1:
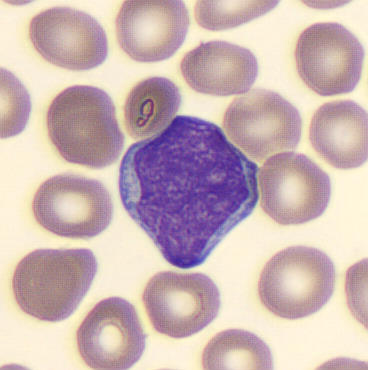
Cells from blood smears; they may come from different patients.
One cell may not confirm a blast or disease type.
Myeloblast.
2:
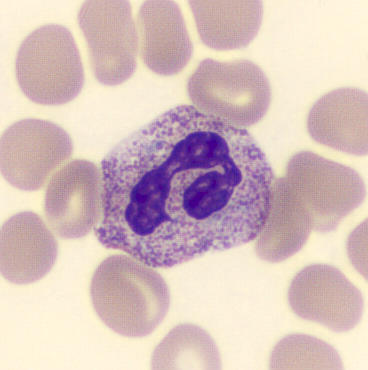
Neutrophil.
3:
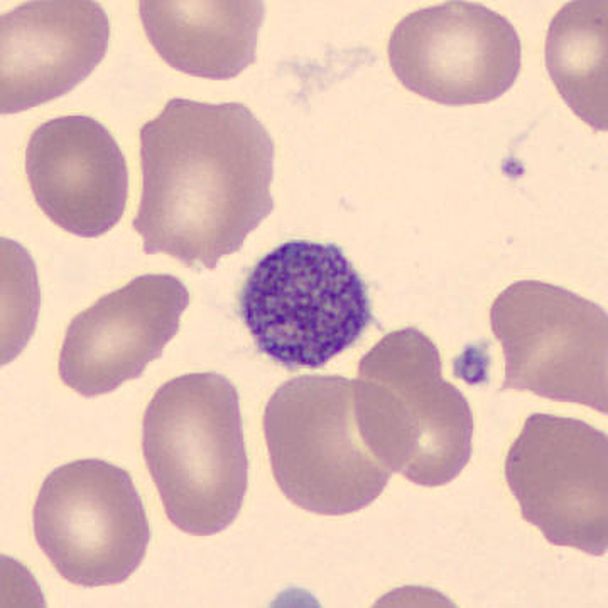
Giant platelet.